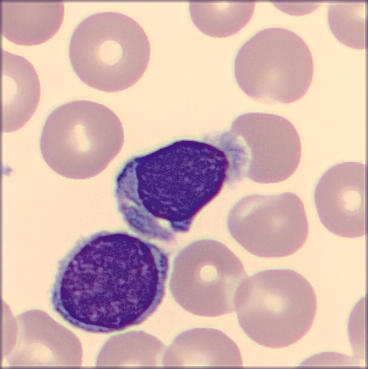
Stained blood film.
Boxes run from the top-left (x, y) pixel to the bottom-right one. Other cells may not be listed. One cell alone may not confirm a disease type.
Chronic lymphocytic leukemia cell: (51, 229) to (168, 333)
Chronic lymphocytic leukemia cell: (114, 133) to (241, 243)